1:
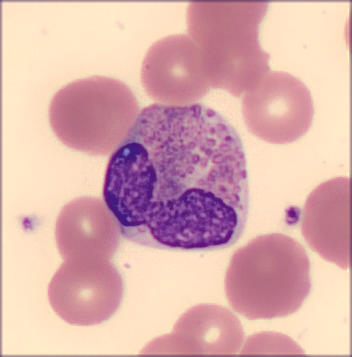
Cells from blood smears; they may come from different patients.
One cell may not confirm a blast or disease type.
Eosinophil.
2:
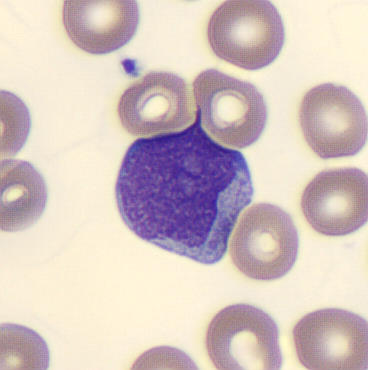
Myeloblast.
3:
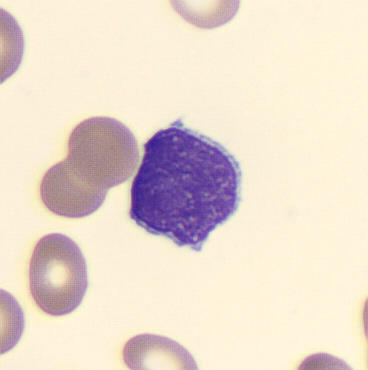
Mantle cell lymphoma cell.
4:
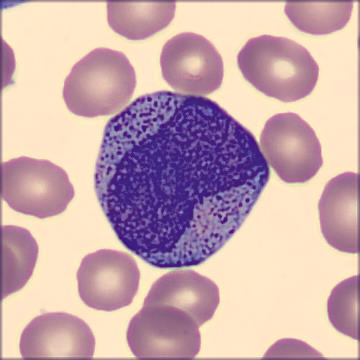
Acute promyelocytic leukemia (AML-M3) cell.